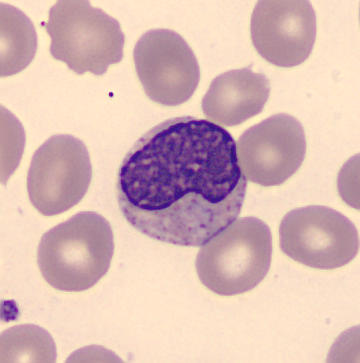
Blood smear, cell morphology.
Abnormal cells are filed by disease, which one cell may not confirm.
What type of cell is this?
The cell is a metamyelocyte.